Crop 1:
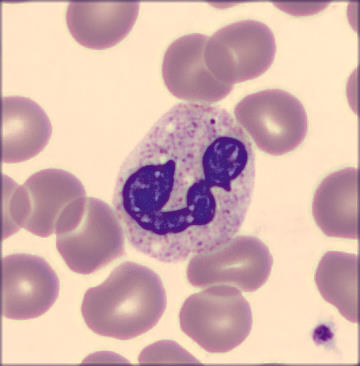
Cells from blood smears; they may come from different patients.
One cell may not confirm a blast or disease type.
Neutrophil.
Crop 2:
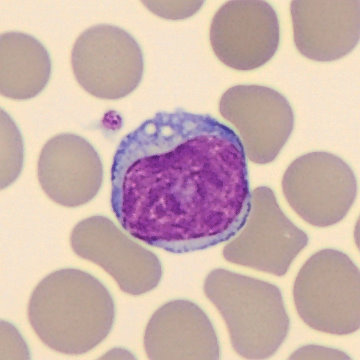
Chronic lymphocytic leukemia cell.
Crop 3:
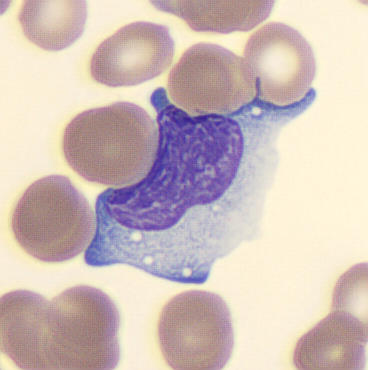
Hyperbasophilic/activated lymphocyte.
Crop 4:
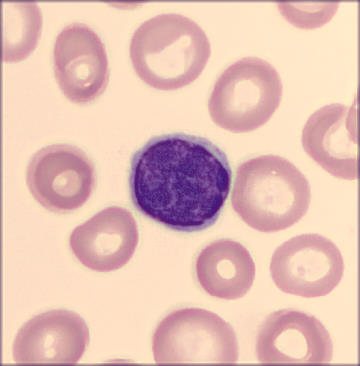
Chronic lymphocytic leukemia cell.
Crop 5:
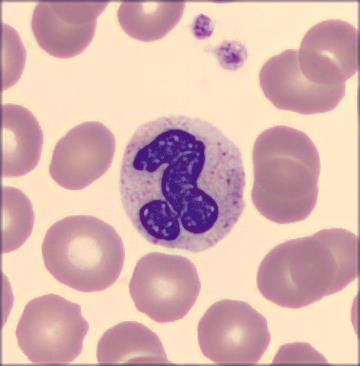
Neutrophil.
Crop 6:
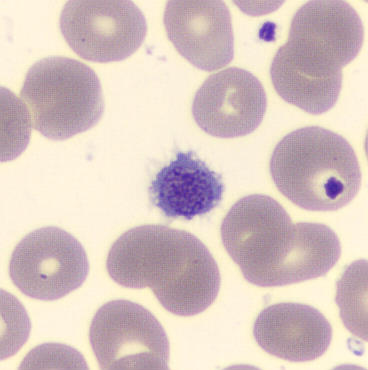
Giant platelet.